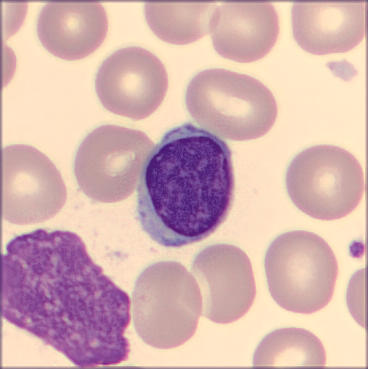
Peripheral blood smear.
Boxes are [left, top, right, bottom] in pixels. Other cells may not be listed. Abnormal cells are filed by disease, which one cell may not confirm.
Lysed cell: [3, 208, 124, 369]
Chronic lymphocytic leukemia cell: [136, 122, 236, 247]